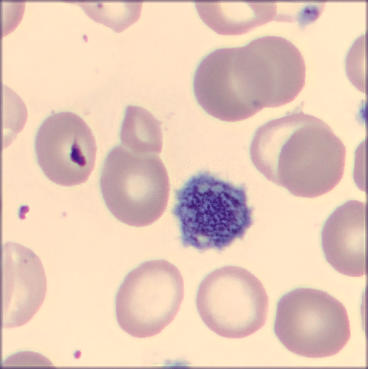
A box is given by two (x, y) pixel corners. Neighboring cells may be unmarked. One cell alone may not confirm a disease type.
Blood smear, cell morphology.
Giant platelet: (170, 169)-(252, 253)